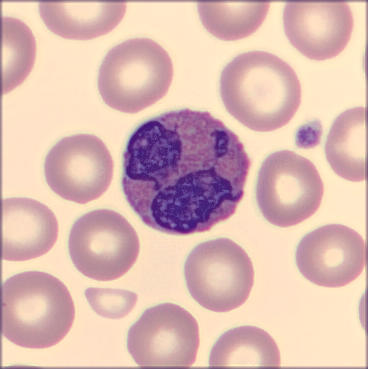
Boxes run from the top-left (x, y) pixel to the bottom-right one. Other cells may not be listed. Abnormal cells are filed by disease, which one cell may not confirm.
Microscope photo of a blood film.
Eosinophil: (119, 105) to (250, 238)